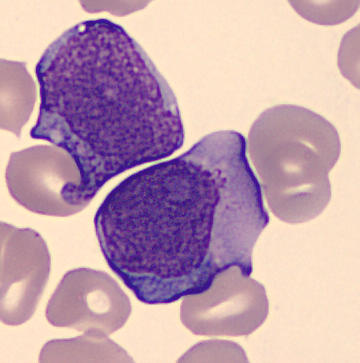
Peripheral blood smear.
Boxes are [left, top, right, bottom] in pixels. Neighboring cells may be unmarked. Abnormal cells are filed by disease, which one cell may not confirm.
Myeloblast: [29, 15, 183, 200]
Myeloblast: [91, 135, 269, 305]